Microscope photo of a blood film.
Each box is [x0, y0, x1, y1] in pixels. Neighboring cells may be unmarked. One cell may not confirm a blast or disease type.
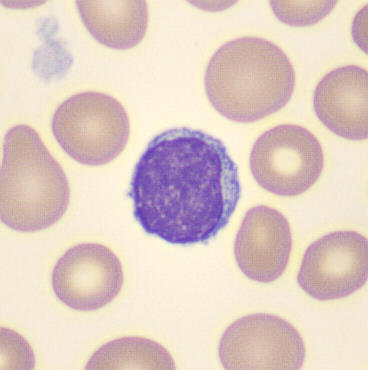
Lymphocyte: [127, 123, 243, 249]